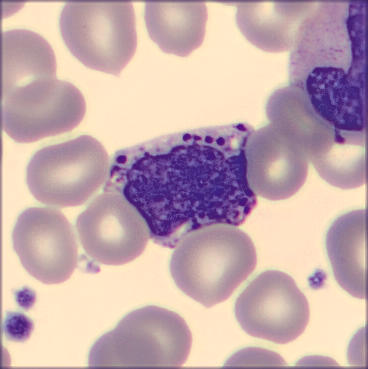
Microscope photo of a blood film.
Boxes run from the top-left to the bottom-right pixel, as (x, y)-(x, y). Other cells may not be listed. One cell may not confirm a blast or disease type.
Basophil: (104, 123)-(258, 250)